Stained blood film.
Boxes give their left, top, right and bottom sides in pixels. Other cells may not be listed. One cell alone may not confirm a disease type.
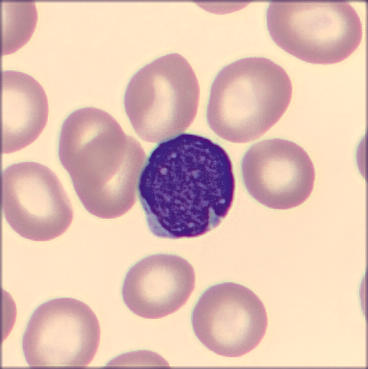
Lymphoblast: left=137, top=132, right=236, bottom=241